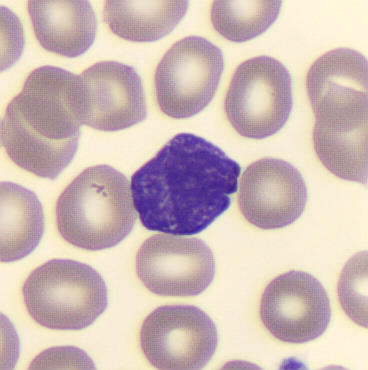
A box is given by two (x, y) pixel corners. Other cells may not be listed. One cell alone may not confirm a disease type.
Blood smear, cell morphology.
(128, 129)-(241, 237): follicular lymphoma cell